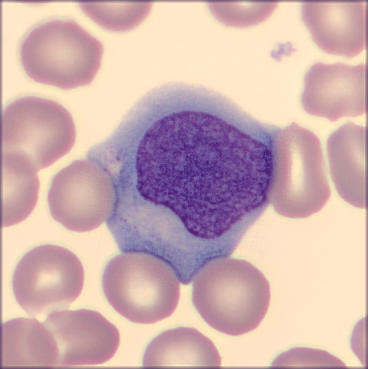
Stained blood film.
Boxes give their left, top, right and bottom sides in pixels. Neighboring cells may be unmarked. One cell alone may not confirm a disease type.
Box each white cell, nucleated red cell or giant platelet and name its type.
Hyperbasophilic/activated lymphocyte: left=99, top=81, right=281, bottom=286